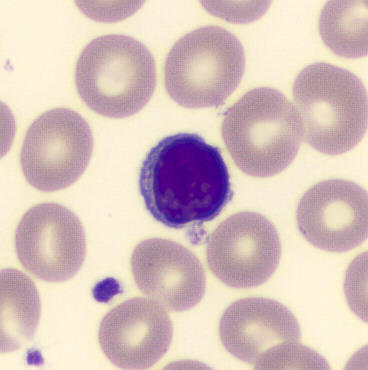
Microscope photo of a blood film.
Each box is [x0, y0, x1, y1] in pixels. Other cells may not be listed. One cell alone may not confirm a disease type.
Lymphocyte: [136, 130, 232, 230]